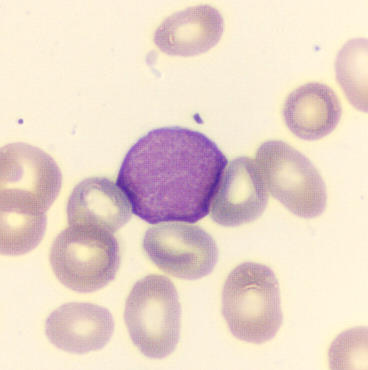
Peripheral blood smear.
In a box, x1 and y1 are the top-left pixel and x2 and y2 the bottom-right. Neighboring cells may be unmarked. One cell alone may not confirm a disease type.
x1=117 y1=123 x2=228 y2=224: lymphoblast